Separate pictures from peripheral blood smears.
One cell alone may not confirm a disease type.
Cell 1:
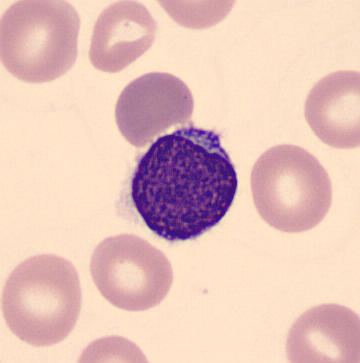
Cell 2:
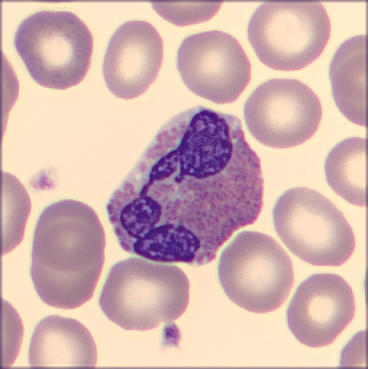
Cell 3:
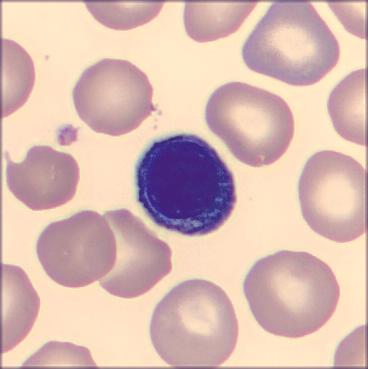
Cell 1: marginal zone lymphoma cell
Cell 2: eosinophil
Cell 3: erythroblast